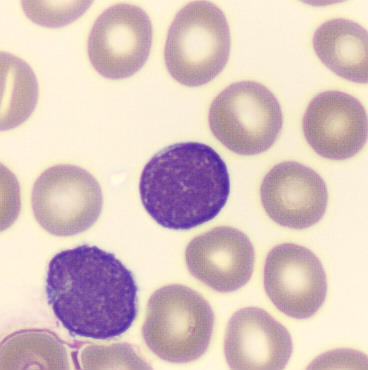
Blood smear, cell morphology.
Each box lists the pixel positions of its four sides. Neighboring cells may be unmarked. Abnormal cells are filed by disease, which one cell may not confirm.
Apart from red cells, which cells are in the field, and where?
Follicular lymphoma cell: left=43, top=242, right=140, bottom=341
Follicular lymphoma cell: left=135, top=137, right=231, bottom=232